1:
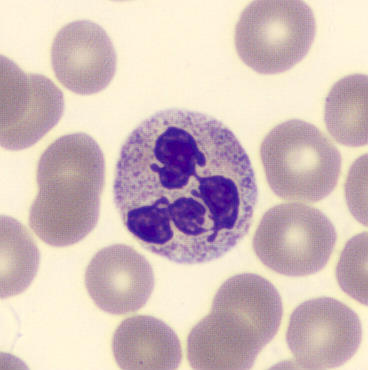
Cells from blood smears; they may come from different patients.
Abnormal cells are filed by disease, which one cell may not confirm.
Neutrophil.
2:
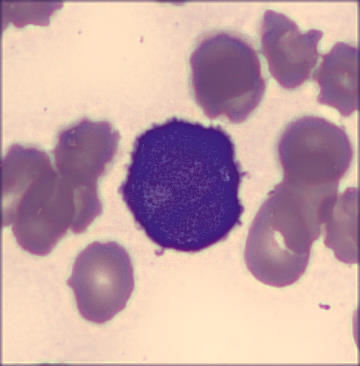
Acute promyelocytic leukemia (AML-M3) cell.
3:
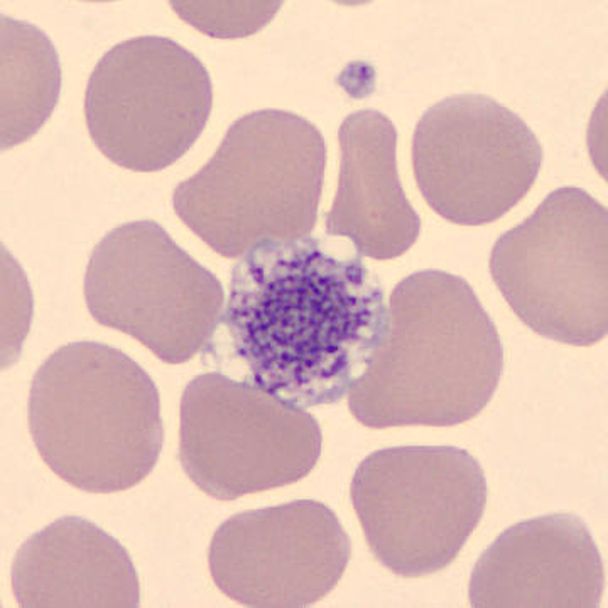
Giant platelet.